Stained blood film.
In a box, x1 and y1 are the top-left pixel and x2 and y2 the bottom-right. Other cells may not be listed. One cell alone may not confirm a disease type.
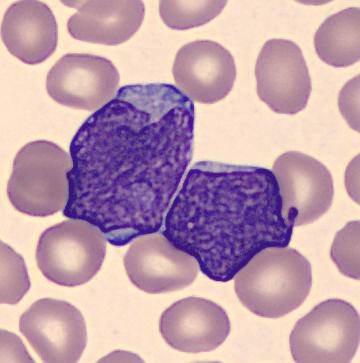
Lymphoblast: x1=60 y1=82 x2=198 y2=245
Lymphoblast: x1=164 y1=159 x2=292 y2=281